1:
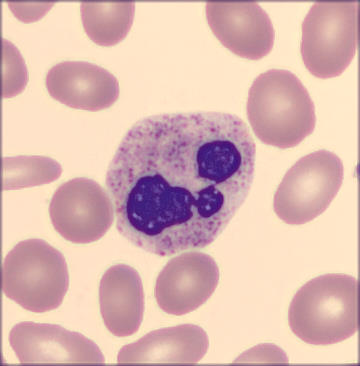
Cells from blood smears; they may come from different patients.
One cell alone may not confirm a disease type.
Neutrophil.
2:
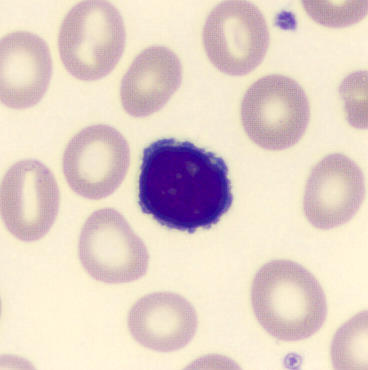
Lymphocyte.
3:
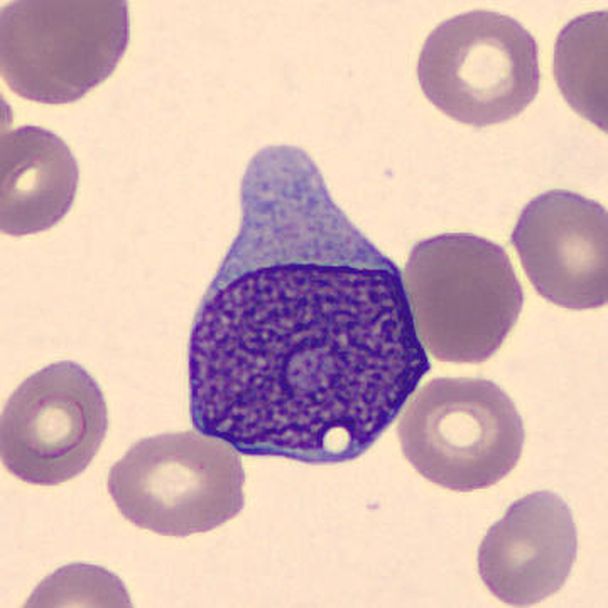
Myeloblast.
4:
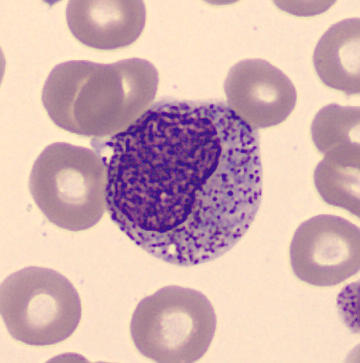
Myelocyte.